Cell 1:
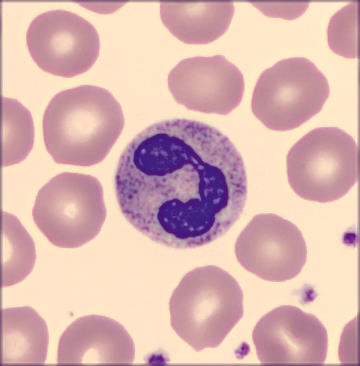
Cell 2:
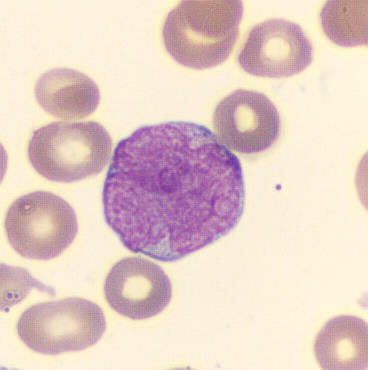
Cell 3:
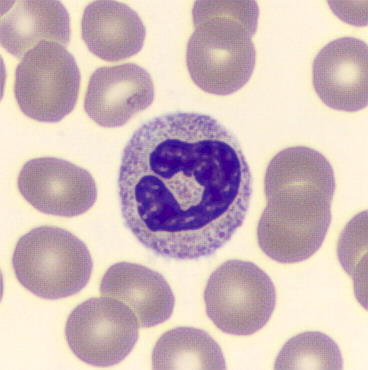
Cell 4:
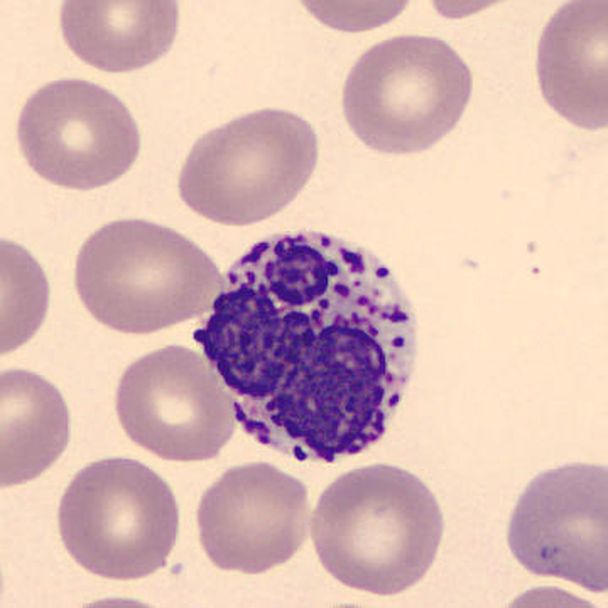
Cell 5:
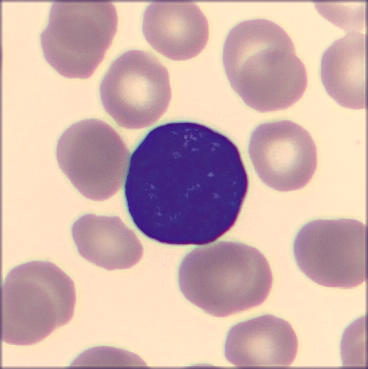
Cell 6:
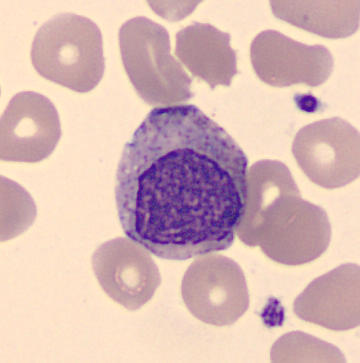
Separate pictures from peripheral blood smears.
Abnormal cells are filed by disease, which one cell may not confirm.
Cell 1: neutrophil
Cell 2: acute promyelocytic leukemia (AML-M3) cell
Cell 3: neutrophil
Cell 4: basophil
Cell 5: lymphoblast
Cell 6: myelocyte